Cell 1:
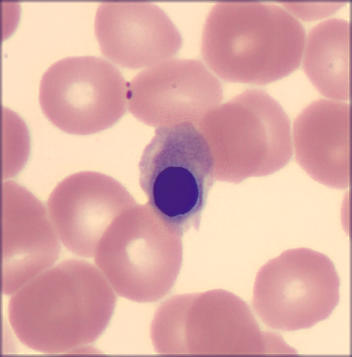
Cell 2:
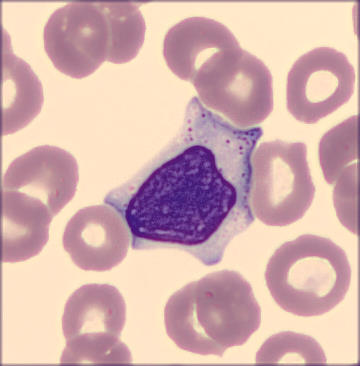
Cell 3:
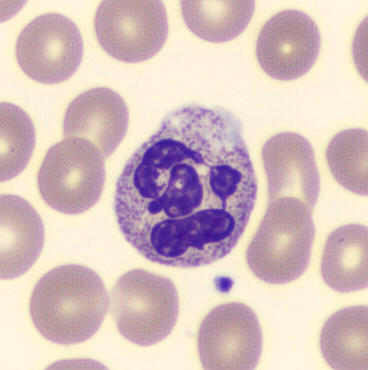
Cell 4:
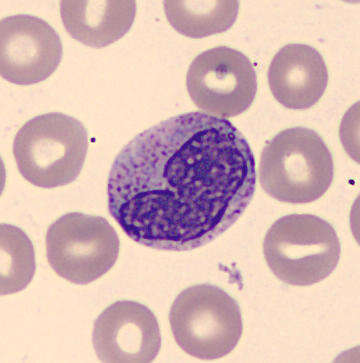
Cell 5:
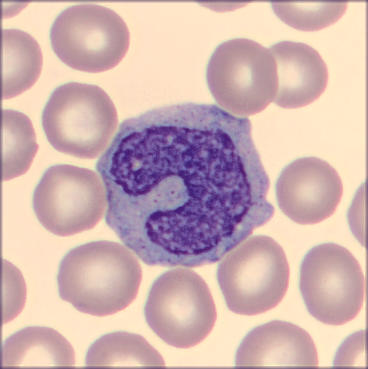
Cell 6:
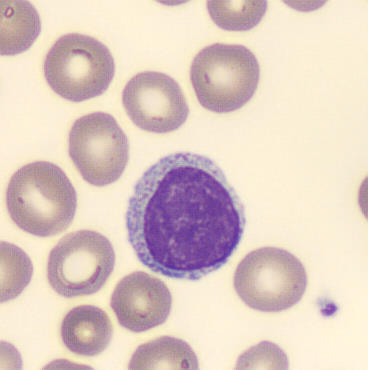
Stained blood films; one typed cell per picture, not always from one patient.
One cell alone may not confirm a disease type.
Cell 1: erythroblast
Cell 2: large granular lymphocyte
Cell 3: neutrophil
Cell 4: metamyelocyte
Cell 5: monocyte
Cell 6: large granular lymphocyte